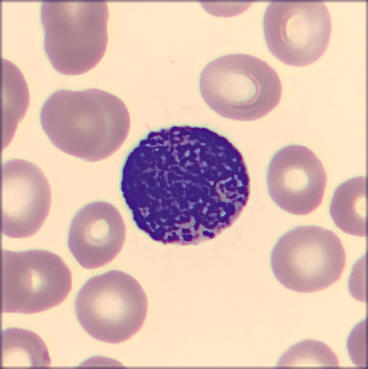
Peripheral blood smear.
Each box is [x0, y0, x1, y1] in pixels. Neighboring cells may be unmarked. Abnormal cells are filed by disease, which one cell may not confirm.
[118, 122, 253, 248]: basophil